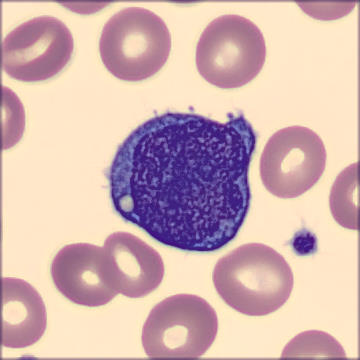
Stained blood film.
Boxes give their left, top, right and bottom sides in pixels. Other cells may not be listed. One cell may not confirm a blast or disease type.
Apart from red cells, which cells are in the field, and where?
Acute promyelocytic leukemia (AML-M3) cell: left=105, top=105, right=257, bottom=252